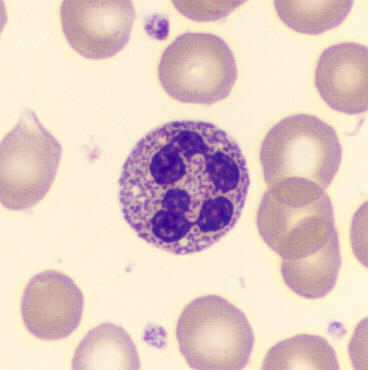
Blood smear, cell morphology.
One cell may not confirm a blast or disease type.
Classified as a neutrophil.